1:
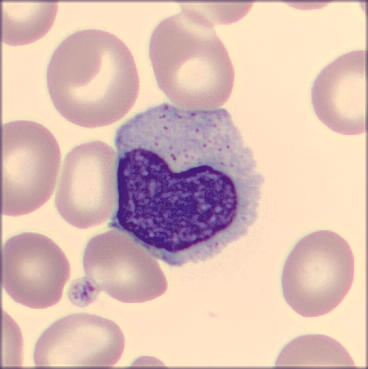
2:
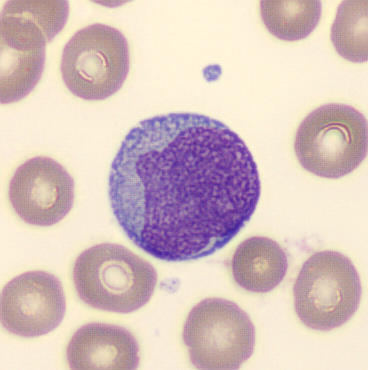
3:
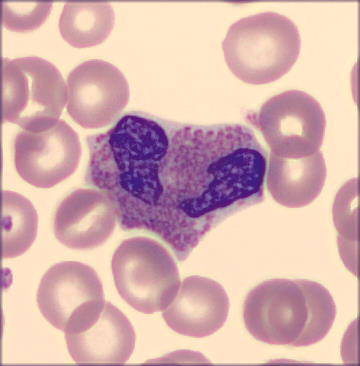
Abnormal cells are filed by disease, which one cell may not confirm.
Stained blood films; one typed cell per picture, not always from one patient.
1: large granular lymphocyte
2: monoblast
3: eosinophil